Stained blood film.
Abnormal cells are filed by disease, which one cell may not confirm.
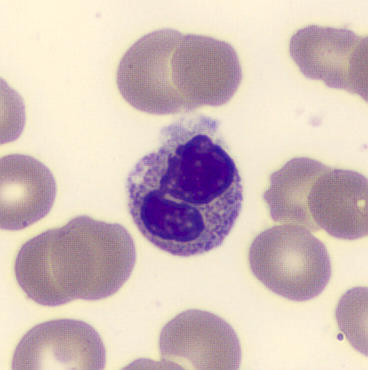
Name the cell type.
The cell is a neutrophil.